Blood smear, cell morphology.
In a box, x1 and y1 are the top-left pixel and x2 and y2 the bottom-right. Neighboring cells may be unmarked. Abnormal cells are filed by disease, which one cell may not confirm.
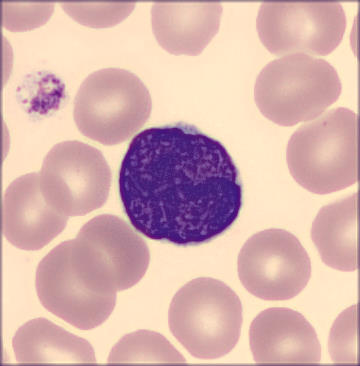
x1=116 y1=121 x2=244 y2=247: Sézary cell